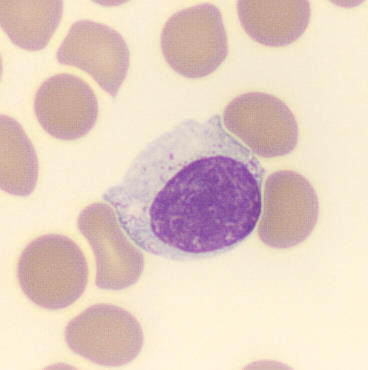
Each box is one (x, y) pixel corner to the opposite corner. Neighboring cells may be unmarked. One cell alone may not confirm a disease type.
Stained blood film.
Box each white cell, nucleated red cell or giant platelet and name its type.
Large granular lymphocyte: (106, 117) to (267, 263)